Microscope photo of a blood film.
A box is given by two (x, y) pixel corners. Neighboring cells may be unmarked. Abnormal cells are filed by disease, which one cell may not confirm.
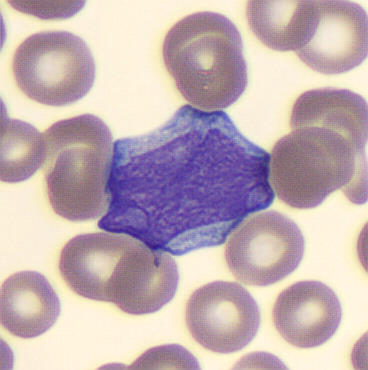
Myeloblast: (96, 99)-(277, 258)